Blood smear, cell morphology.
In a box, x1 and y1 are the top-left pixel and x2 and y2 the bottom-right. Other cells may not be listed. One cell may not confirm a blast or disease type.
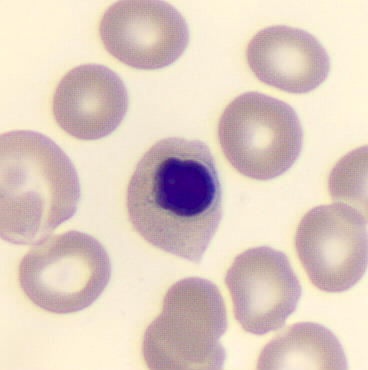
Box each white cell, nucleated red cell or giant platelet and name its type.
Erythroblast: x1=126 y1=136 x2=224 y2=261